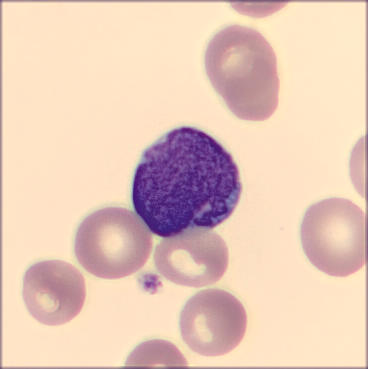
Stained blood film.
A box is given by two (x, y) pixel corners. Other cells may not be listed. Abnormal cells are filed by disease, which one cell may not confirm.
Lymphoblast: (129, 123)-(242, 240)